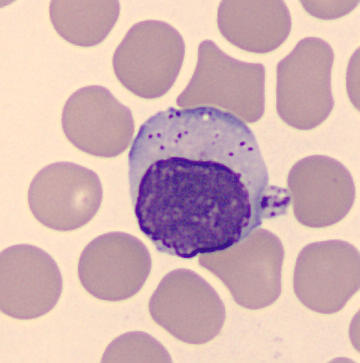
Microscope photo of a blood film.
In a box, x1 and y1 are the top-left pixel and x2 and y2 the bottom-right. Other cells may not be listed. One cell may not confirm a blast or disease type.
x1=128 y1=104 x2=267 y2=262: large granular lymphocyte